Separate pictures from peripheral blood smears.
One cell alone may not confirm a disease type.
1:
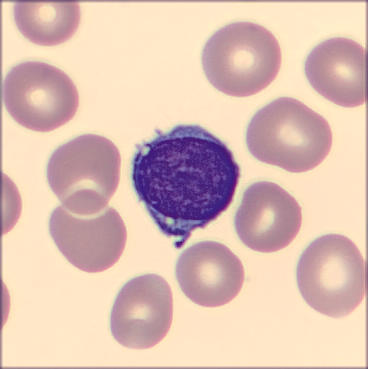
Lymphocyte.
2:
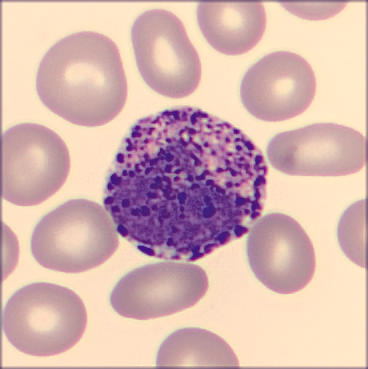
Basophil.
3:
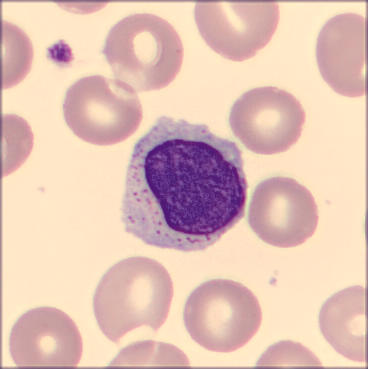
Large granular lymphocyte.